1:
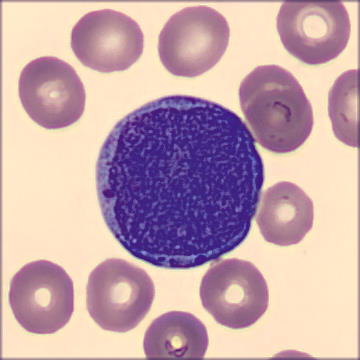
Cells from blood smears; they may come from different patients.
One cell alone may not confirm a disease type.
Acute promyelocytic leukemia (AML-M3) cell.
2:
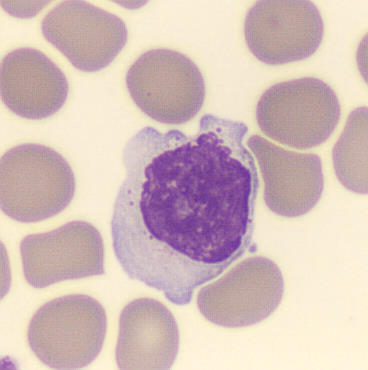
Large granular lymphocyte.
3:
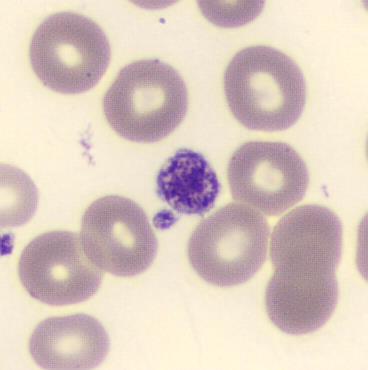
Giant platelet.